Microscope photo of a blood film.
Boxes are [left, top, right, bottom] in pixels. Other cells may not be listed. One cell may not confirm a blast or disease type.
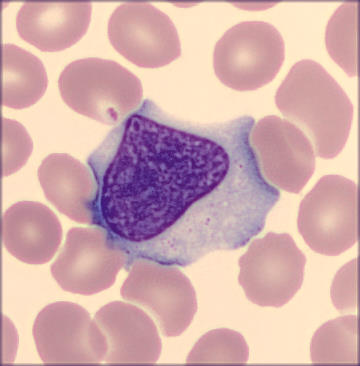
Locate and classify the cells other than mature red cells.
Hyperbasophilic/activated lymphocyte: [84, 100, 279, 270]